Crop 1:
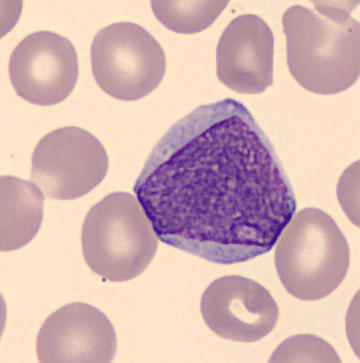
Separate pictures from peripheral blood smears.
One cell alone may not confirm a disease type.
Mantle cell lymphoma cell.
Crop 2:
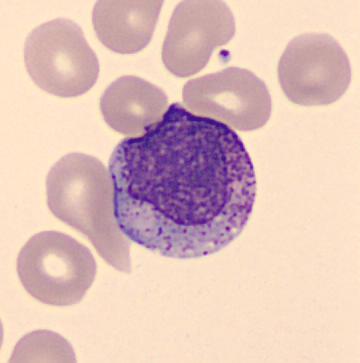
Myelocyte.
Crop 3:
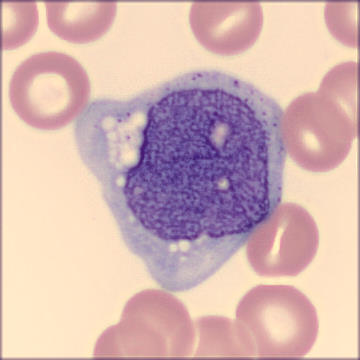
Monoblast.